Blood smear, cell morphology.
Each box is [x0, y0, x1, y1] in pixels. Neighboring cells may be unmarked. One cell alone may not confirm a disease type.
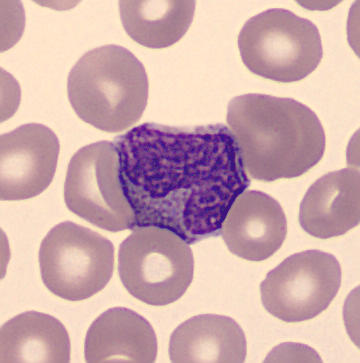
[107, 118, 248, 245]: metamyelocyte